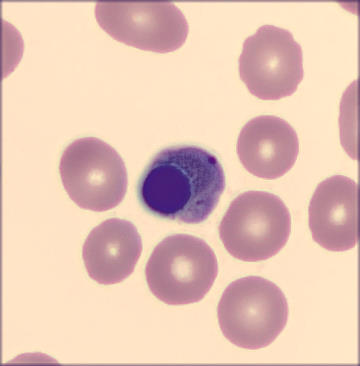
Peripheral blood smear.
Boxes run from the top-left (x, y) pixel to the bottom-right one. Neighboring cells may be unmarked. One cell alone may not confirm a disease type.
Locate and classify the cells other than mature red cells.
Erythroblast: (135, 143) to (227, 223)